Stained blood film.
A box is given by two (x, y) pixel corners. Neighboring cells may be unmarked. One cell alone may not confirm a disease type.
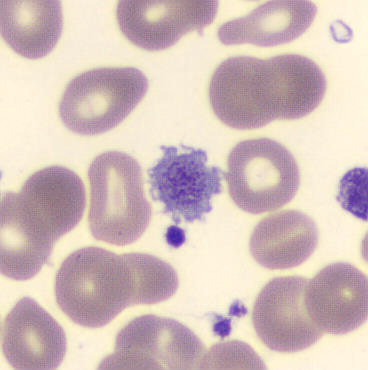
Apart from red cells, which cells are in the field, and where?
Giant platelet: (148, 143)-(221, 223)